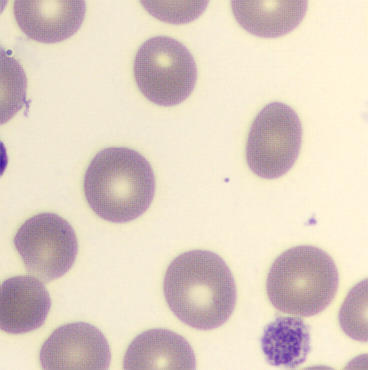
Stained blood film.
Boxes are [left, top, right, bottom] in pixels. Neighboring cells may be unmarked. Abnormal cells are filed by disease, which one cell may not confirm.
Giant platelet: [259, 304, 315, 364]